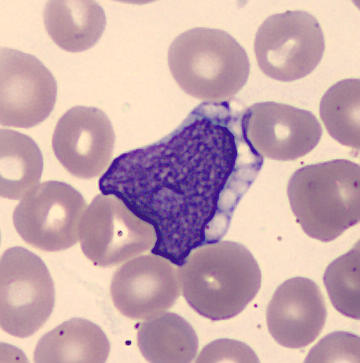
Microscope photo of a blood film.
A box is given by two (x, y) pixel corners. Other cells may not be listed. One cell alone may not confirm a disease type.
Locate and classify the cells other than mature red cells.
Myeloblast: (97, 100)-(264, 265)